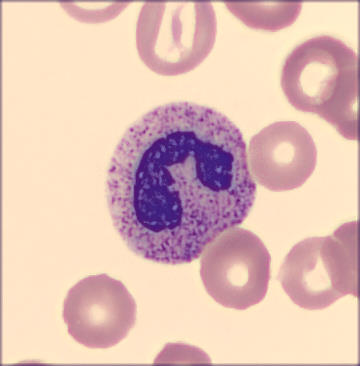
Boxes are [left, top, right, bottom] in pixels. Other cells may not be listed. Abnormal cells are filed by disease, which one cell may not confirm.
Stained blood film.
Neutrophil: [103, 98, 255, 266]